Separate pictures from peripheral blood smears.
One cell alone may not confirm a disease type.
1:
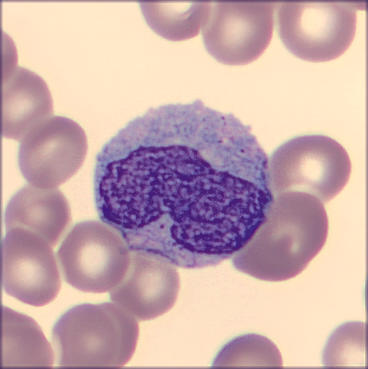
Monocyte.
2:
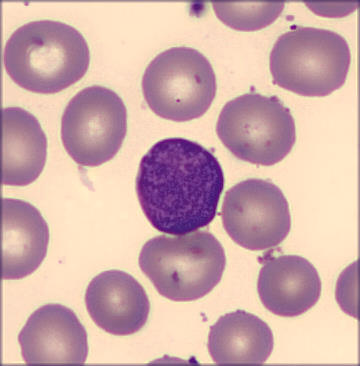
Follicular lymphoma cell.
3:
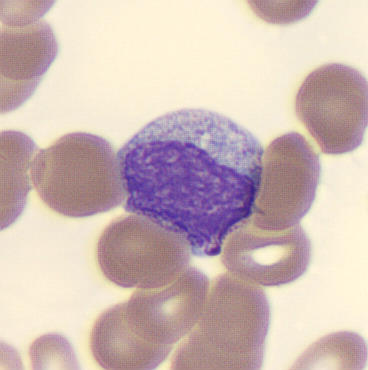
Myelocyte.
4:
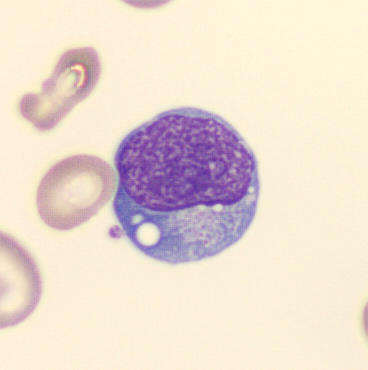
Hyperbasophilic/activated lymphocyte.
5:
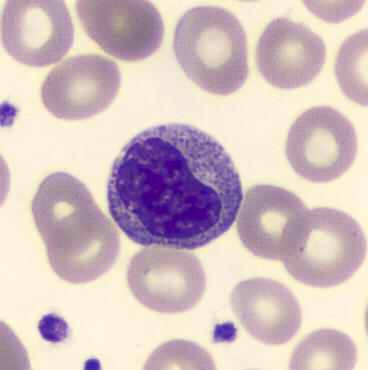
Metamyelocyte.
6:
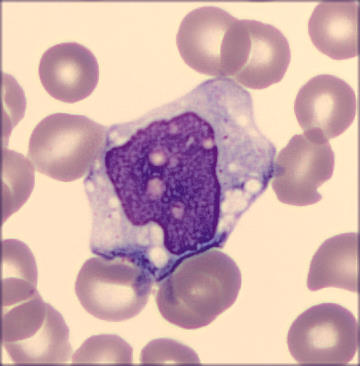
Monocyte.